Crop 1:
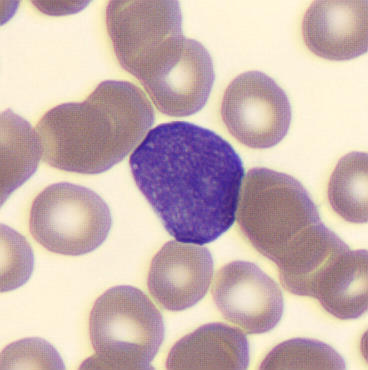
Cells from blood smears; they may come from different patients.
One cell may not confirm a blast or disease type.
Undifferentiated blast.
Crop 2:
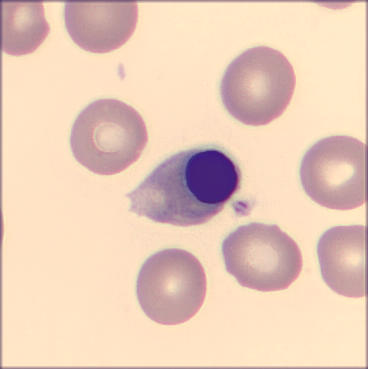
Erythroblast.
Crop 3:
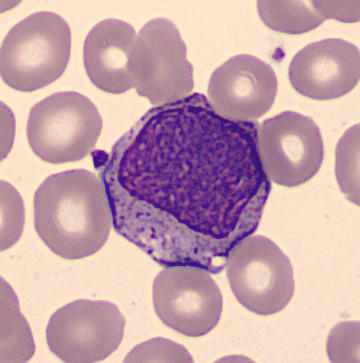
Myelocyte.